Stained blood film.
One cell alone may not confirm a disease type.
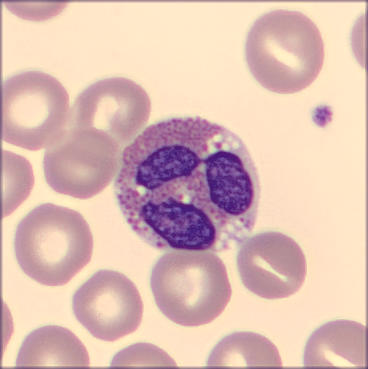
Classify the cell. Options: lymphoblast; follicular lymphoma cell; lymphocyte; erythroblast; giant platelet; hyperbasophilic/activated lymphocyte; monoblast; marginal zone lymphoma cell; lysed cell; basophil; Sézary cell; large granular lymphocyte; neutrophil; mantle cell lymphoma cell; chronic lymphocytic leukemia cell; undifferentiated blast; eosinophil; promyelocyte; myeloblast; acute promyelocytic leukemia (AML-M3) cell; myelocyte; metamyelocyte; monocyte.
Eosinophil.